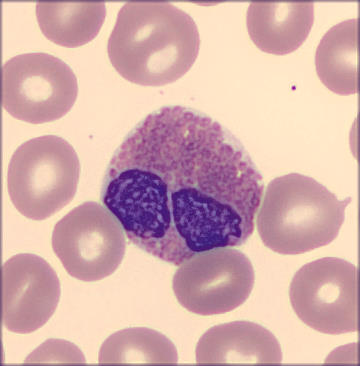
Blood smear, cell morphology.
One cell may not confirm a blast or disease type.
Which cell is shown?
Eosinophil.